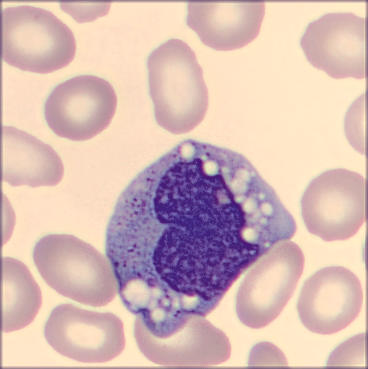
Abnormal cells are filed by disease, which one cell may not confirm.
Blood smear, cell morphology.
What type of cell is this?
This is a monocyte.